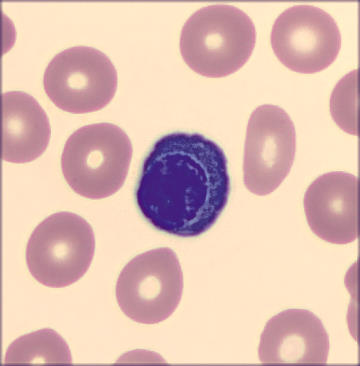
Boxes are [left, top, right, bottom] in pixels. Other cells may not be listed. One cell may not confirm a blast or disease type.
Peripheral blood smear.
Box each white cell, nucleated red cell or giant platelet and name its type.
Erythroblast: [134, 130, 231, 238]